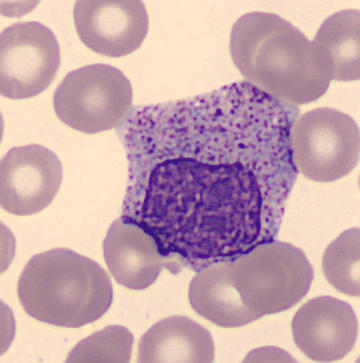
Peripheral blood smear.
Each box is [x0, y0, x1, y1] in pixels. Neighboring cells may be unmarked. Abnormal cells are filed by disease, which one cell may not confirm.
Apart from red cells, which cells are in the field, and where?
Promyelocyte: [115, 75, 303, 276]